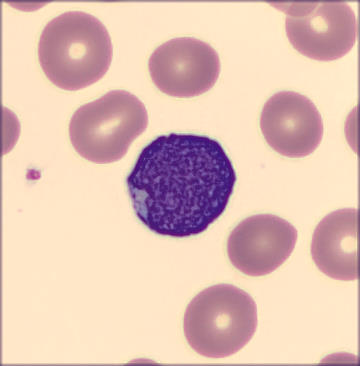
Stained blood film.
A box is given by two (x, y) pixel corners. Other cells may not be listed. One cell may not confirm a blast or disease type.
(124, 131)-(237, 238): lymphoblast